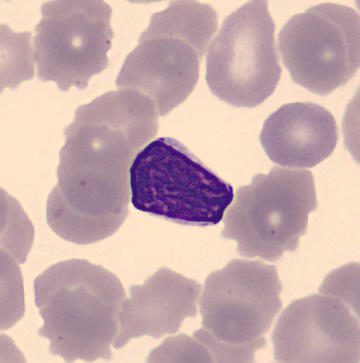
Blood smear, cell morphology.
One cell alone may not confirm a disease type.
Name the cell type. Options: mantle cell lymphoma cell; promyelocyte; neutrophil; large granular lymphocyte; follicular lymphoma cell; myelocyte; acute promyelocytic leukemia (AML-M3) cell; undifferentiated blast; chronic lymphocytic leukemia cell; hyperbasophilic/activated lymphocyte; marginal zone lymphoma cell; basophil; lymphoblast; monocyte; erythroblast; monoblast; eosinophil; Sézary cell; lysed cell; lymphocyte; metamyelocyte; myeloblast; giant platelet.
Follicular lymphoma cell.